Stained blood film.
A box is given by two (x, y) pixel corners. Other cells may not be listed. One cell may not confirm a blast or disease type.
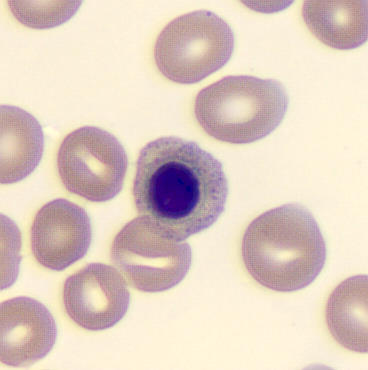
Erythroblast: (131, 135)-(229, 239)